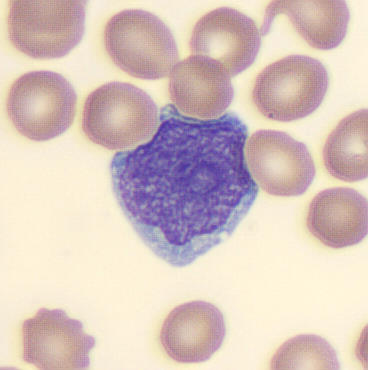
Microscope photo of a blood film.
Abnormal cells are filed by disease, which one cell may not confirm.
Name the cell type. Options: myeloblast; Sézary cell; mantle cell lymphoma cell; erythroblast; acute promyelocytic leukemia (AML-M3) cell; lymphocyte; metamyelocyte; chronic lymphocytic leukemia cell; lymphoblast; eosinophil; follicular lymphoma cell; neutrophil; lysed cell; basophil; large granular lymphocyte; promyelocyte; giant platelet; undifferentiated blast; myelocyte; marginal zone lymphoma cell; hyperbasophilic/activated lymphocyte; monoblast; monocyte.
This is a lymphoblast.